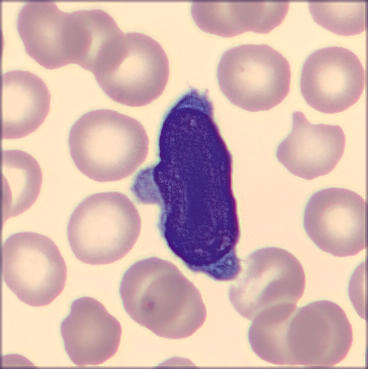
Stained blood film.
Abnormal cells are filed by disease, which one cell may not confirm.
Lymphoblast.